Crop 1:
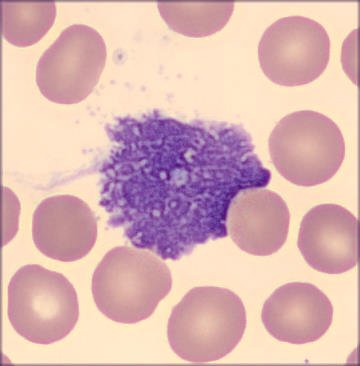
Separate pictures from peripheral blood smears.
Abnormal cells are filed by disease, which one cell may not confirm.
Lysed cell.
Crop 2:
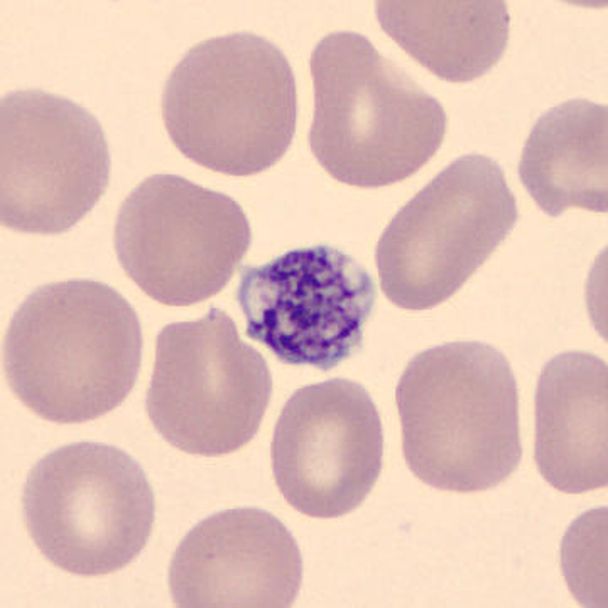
Giant platelet.
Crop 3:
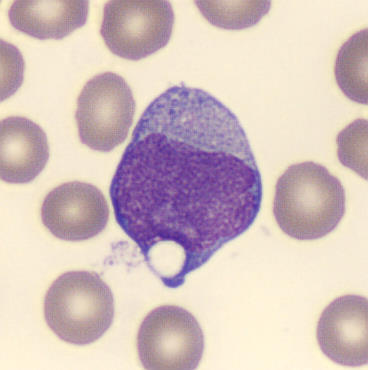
Undifferentiated blast.
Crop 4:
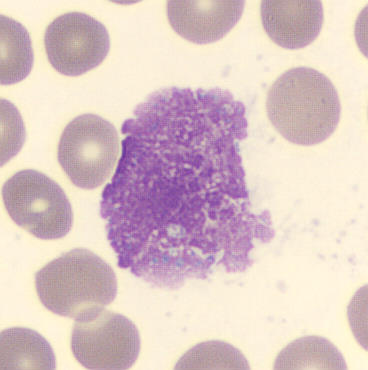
Lysed cell.
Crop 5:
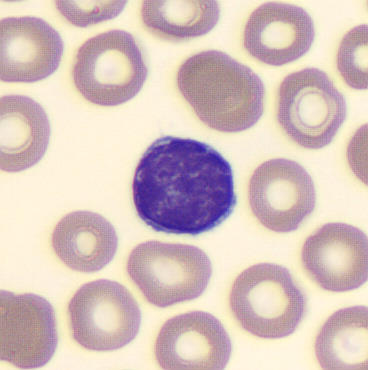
Chronic lymphocytic leukemia cell.
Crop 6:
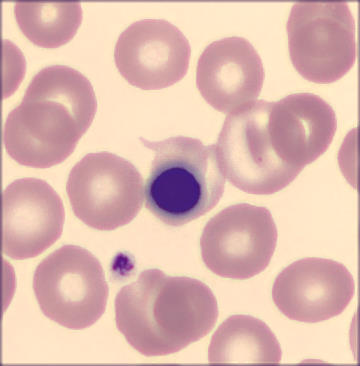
Erythroblast.